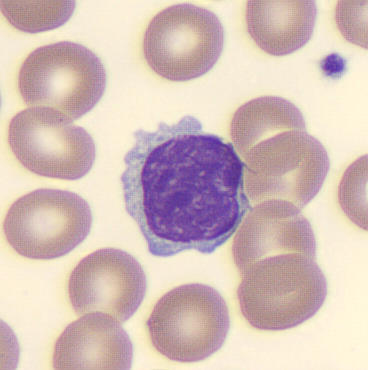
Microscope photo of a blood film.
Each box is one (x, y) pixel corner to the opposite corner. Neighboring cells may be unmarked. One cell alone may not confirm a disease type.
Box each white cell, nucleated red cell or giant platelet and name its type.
Chronic lymphocytic leukemia cell: (117, 115) to (247, 260)